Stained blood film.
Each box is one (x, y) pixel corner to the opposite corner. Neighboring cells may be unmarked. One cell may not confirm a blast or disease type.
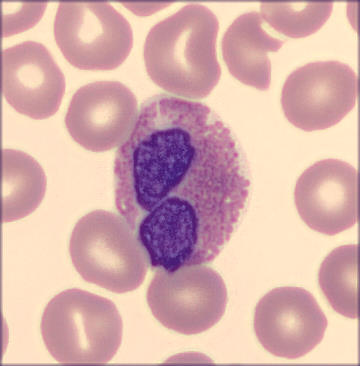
(111, 97) to (252, 274): eosinophil